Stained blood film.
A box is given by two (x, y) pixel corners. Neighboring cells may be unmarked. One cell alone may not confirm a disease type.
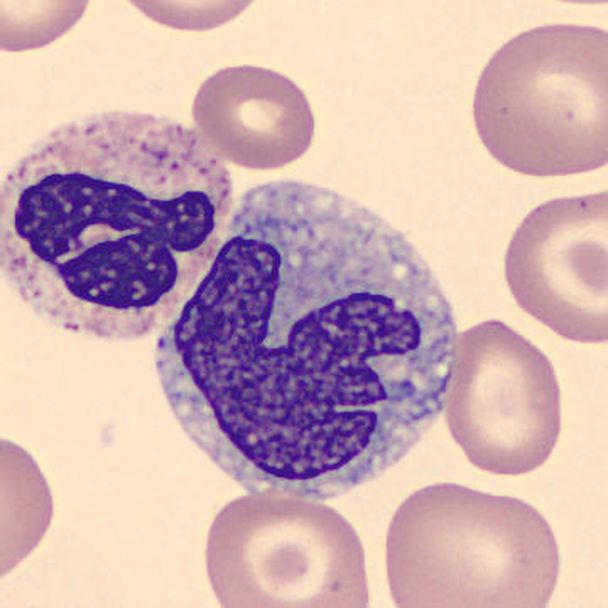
(0, 107)-(230, 344): neutrophil
(153, 176)-(452, 499): monocyte